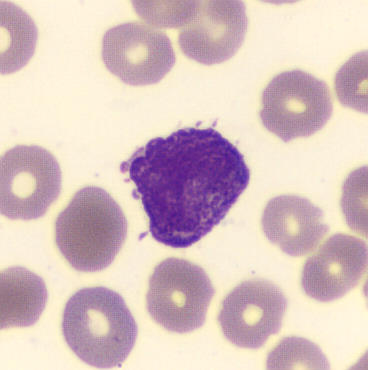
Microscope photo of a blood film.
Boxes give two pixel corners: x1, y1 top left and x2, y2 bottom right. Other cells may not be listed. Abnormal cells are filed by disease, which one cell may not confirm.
Acute promyelocytic leukemia (AML-M3) cell: x1=123 y1=123 x2=252 y2=250